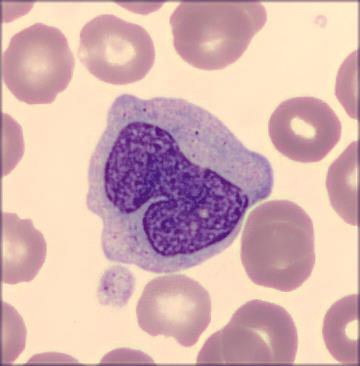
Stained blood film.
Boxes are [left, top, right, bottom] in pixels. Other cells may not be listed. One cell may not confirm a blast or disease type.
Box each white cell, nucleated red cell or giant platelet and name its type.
Monocyte: [84, 92, 270, 276]